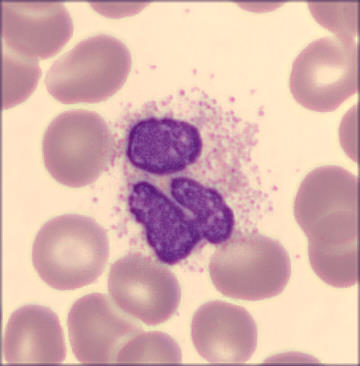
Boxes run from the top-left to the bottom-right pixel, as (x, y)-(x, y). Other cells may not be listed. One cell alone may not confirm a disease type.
Blood smear, cell morphology.
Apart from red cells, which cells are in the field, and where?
Lysed cell: (119, 92)-(256, 273)